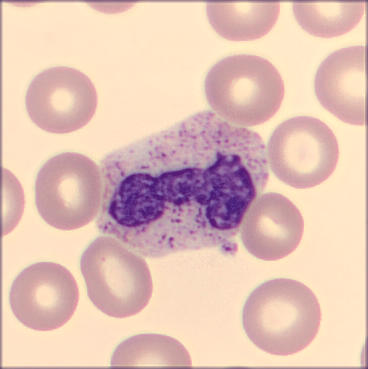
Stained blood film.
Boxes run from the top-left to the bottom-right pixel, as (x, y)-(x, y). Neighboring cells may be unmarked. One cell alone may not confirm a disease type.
Neutrophil: (95, 107)-(268, 261)